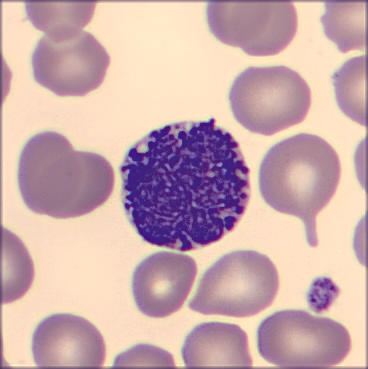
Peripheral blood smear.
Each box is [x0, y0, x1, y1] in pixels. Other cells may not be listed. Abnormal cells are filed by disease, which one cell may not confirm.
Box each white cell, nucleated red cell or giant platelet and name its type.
Basophil: [117, 117, 253, 253]